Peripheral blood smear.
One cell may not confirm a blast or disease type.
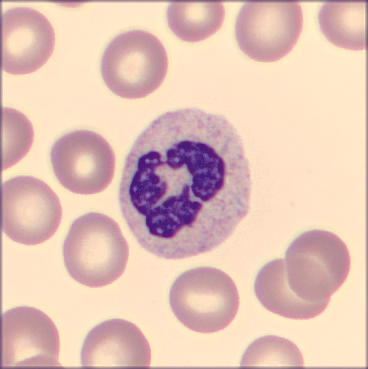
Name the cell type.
The cell is a neutrophil.